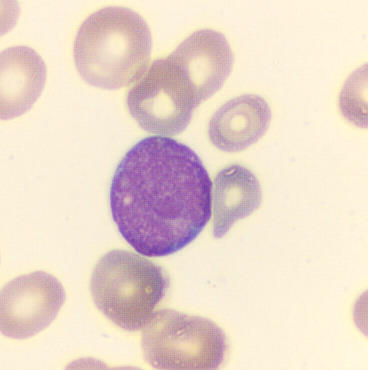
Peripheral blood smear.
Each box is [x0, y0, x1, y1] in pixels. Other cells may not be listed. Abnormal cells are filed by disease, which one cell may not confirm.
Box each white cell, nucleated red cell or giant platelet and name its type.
Lymphoblast: [106, 133, 214, 260]